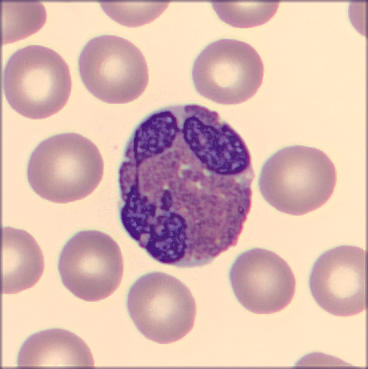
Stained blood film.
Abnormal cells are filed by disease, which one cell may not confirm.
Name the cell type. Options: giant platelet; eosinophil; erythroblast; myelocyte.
The cell is an eosinophil.